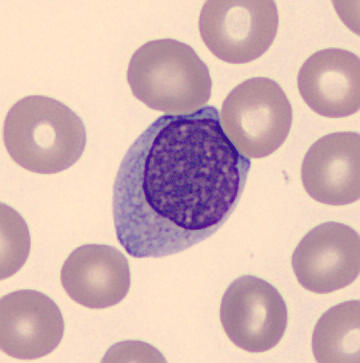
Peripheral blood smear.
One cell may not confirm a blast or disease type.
The cell is a hyperbasophilic/activated lymphocyte.